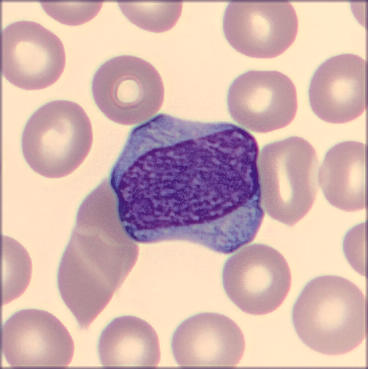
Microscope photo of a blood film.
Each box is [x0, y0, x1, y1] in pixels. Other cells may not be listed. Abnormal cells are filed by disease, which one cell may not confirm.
[108, 109, 264, 255]: hyperbasophilic/activated lymphocyte